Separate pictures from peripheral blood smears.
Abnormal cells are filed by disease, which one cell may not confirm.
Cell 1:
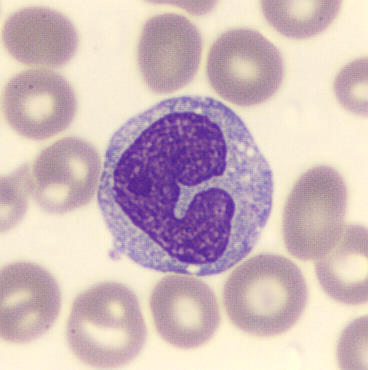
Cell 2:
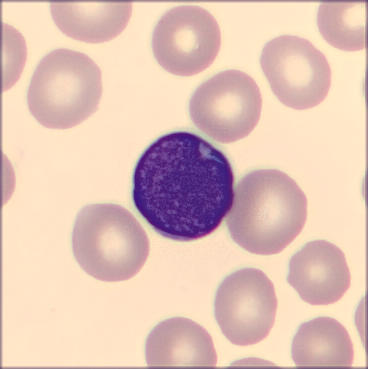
Cell 1: monocyte
Cell 2: lymphoblast